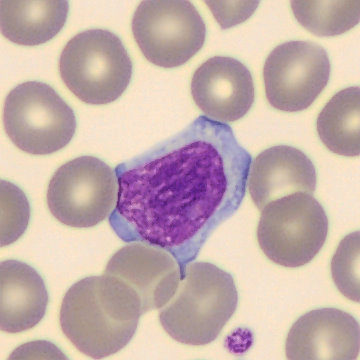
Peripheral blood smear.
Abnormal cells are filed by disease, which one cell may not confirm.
Classified as a hyperbasophilic/activated lymphocyte.